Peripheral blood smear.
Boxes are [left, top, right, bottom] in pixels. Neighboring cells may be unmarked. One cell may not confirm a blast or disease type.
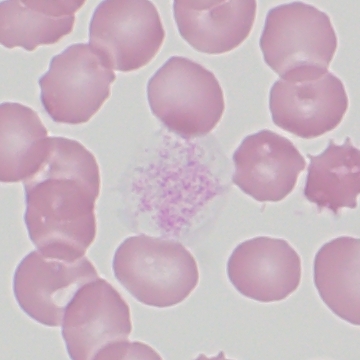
Giant platelet: [118, 129, 233, 246]